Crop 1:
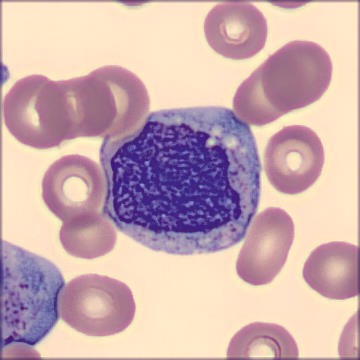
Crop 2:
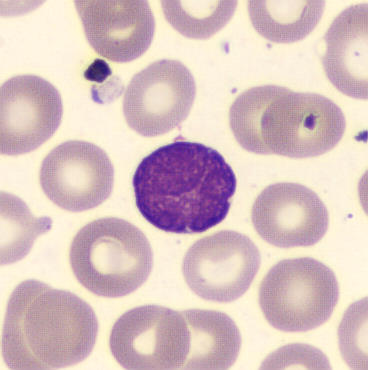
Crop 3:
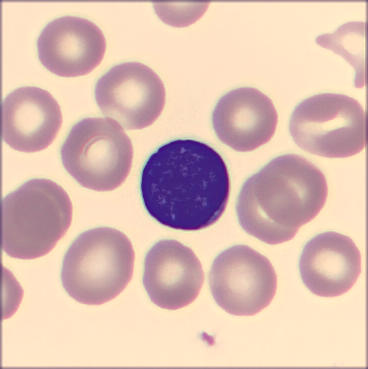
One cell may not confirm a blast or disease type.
Stained blood films; one typed cell per picture, not always from one patient.
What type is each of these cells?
Crop 1: acute promyelocytic leukemia (AML-M3) cell
Crop 2: mantle cell lymphoma cell
Crop 3: lymphoblast